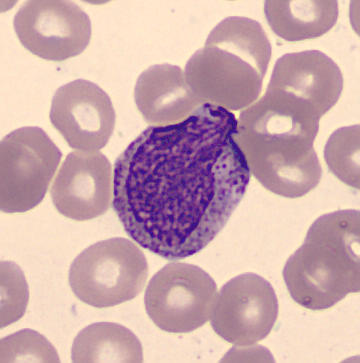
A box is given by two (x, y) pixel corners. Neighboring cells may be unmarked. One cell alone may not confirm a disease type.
Blood smear, cell morphology.
(110, 103)-(252, 260): myelocyte